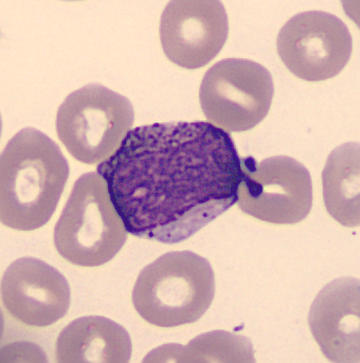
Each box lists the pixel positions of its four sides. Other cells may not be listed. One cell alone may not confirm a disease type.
Peripheral blood smear.
Myelocyte: left=96, top=118, right=243, bottom=245